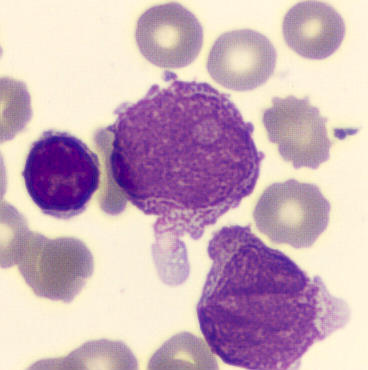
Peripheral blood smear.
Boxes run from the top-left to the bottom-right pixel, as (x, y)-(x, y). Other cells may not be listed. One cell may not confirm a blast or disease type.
Acute promyelocytic leukemia (AML-M3) cell: (99, 76)-(263, 238)
Acute promyelocytic leukemia (AML-M3) cell: (193, 225)-(346, 370)